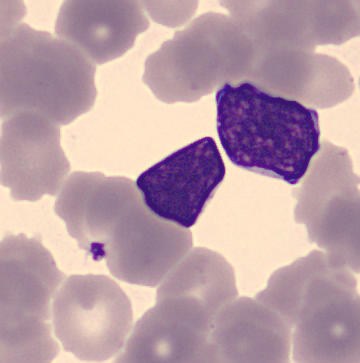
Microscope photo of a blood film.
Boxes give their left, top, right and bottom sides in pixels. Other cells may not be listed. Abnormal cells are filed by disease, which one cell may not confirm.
Follicular lymphoma cell: left=135, top=133, right=227, bottom=226
Follicular lymphoma cell: left=215, top=74, right=320, bottom=184